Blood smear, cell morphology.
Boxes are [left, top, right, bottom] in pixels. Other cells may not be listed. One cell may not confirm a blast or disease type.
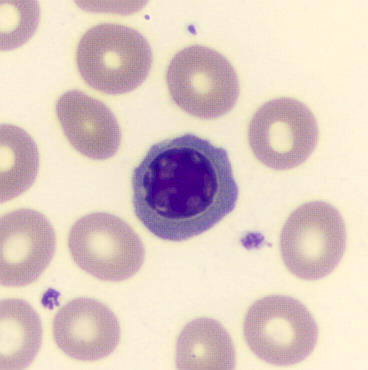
Erythroblast: [130, 130, 240, 242]